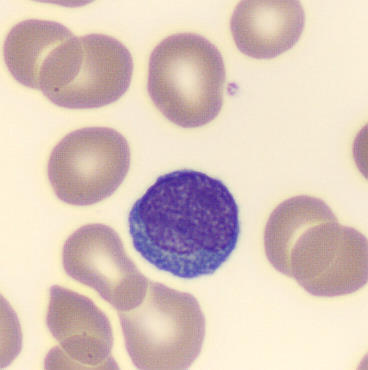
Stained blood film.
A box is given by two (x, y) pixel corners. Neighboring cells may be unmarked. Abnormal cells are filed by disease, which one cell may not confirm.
(126, 164)-(244, 280): hyperbasophilic/activated lymphocyte